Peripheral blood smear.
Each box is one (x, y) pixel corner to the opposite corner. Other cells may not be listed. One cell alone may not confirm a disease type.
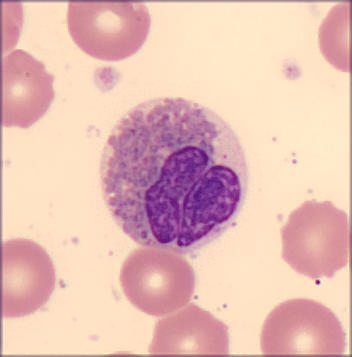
Eosinophil: (97, 95) to (248, 256)